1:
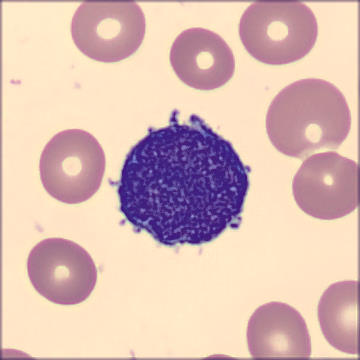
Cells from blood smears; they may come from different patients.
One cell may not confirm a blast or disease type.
Acute promyelocytic leukemia (AML-M3) cell.
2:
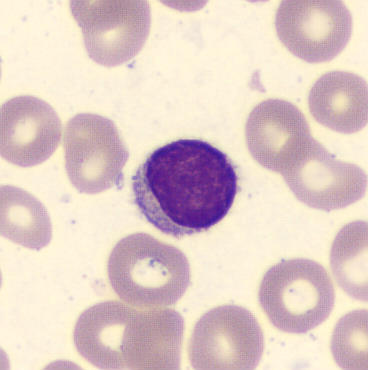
Lymphocyte.
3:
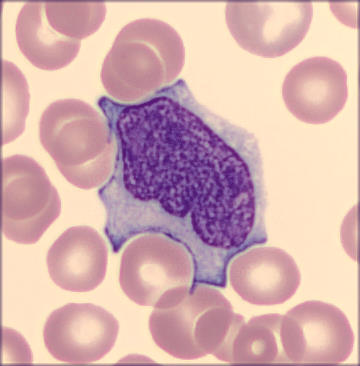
Hyperbasophilic/activated lymphocyte.
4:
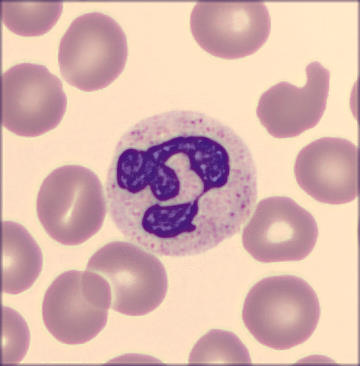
Neutrophil.